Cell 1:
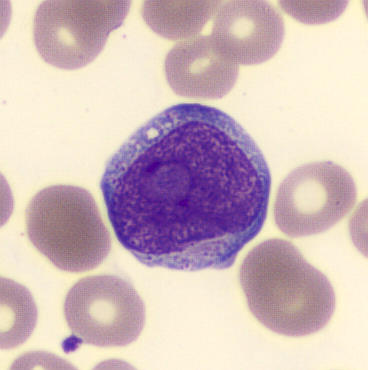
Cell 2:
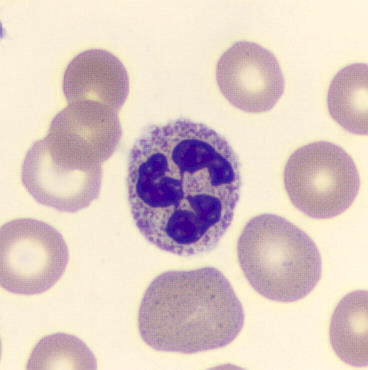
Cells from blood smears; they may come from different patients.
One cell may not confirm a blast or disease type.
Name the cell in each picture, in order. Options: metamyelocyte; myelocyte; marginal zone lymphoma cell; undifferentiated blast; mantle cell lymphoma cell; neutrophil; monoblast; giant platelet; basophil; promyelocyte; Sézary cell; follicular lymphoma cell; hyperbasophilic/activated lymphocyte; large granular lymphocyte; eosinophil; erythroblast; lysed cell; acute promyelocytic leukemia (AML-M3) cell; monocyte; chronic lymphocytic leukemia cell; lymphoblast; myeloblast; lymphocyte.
Cell 1: monoblast
Cell 2: neutrophil